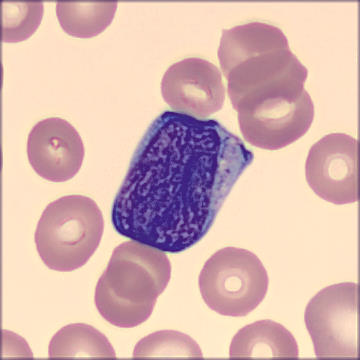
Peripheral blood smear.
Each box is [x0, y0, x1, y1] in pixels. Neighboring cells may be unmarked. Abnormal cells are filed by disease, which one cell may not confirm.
Lymphoblast: [110, 108, 252, 254]